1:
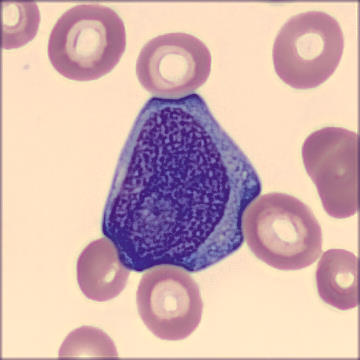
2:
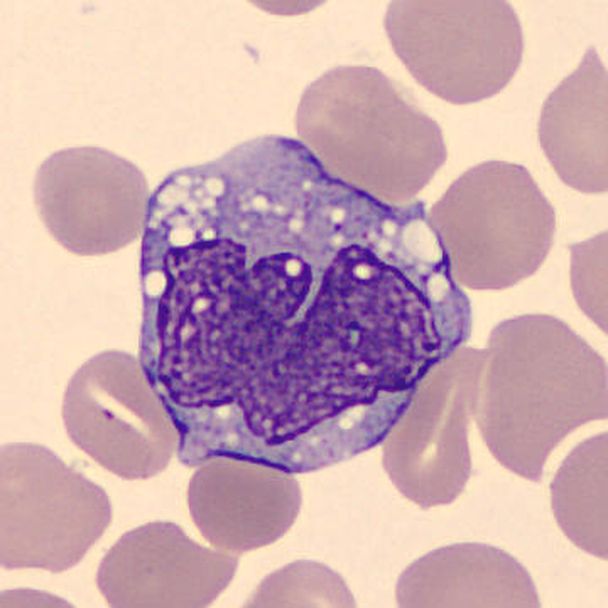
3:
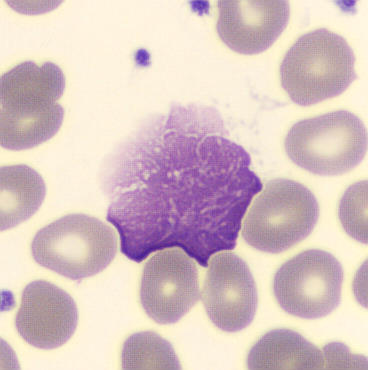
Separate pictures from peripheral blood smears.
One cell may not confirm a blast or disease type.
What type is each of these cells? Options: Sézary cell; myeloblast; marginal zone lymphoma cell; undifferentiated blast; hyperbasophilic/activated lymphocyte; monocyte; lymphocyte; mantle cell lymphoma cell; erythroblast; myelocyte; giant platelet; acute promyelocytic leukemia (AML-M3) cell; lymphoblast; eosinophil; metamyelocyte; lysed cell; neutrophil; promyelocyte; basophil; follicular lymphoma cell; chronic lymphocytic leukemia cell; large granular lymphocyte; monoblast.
1: undifferentiated blast
2: monocyte
3: lysed cell